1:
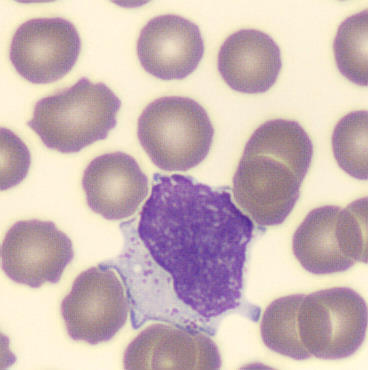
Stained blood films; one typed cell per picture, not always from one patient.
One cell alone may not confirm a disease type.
Large granular lymphocyte.
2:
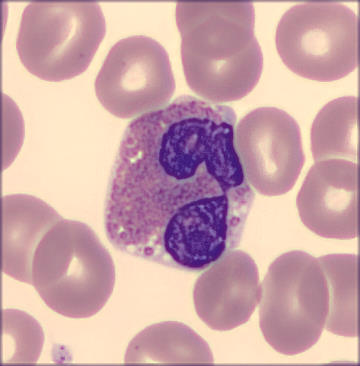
Eosinophil.
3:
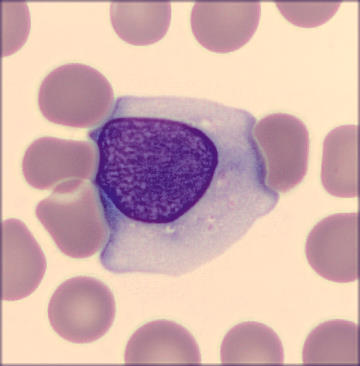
Hyperbasophilic/activated lymphocyte.
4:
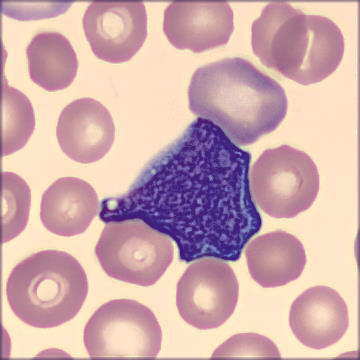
Lymphoblast.
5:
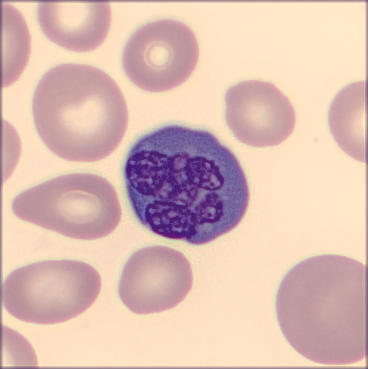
Erythroblast.
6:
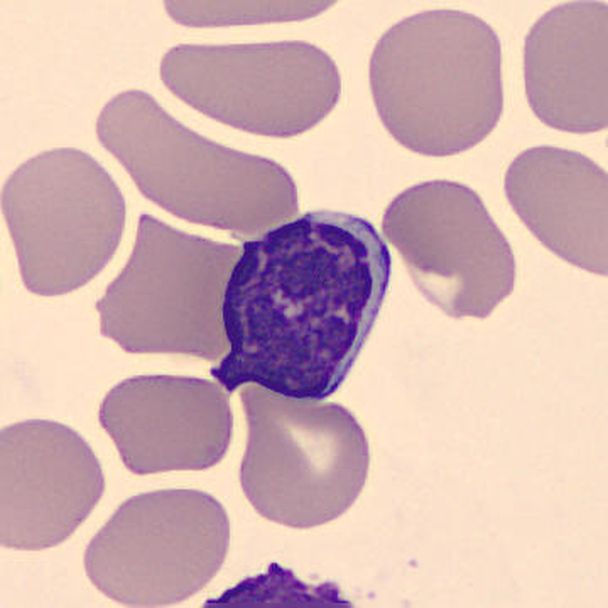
Chronic lymphocytic leukemia cell.
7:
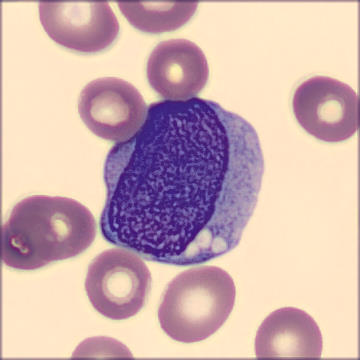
Acute promyelocytic leukemia (AML-M3) cell.
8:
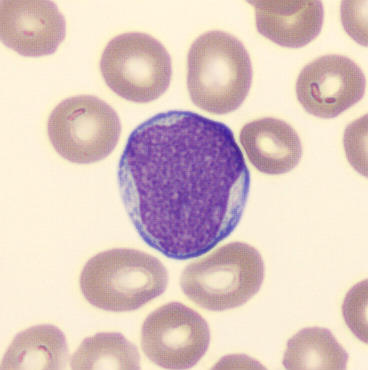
Myeloblast.